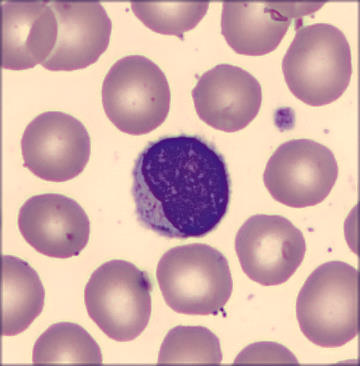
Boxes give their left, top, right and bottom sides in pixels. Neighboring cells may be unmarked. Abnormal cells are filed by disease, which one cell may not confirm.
Blood smear, cell morphology.
Large granular lymphocyte: left=129, top=133, right=232, bottom=240